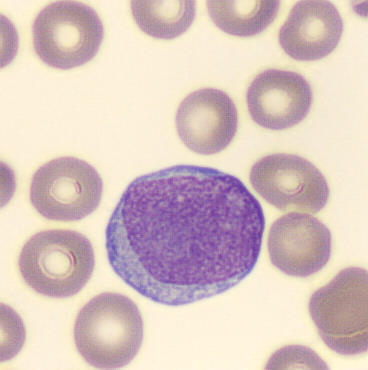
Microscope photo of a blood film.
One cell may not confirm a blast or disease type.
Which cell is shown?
Undifferentiated blast.